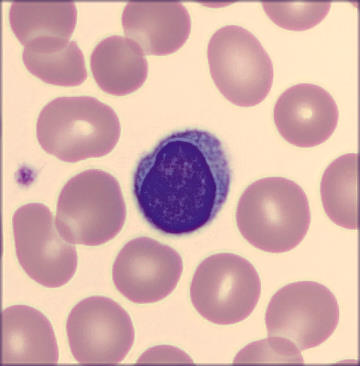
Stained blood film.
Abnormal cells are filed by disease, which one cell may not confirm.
Classified as a lymphocyte.